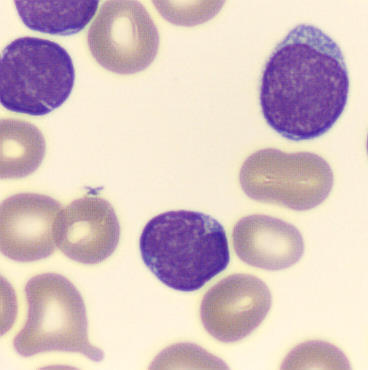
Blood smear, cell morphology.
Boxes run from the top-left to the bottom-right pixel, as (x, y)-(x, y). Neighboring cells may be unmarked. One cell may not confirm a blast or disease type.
Follicular lymphoma cell: (137, 206)-(230, 294)
Follicular lymphoma cell: (256, 22)-(352, 142)